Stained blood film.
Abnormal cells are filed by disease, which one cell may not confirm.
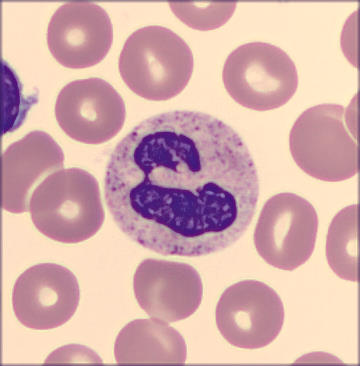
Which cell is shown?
The cell is a neutrophil.